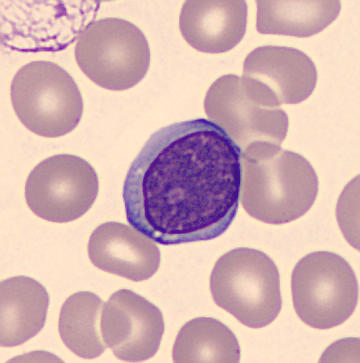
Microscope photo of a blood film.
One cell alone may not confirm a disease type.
This is a lymphocyte.